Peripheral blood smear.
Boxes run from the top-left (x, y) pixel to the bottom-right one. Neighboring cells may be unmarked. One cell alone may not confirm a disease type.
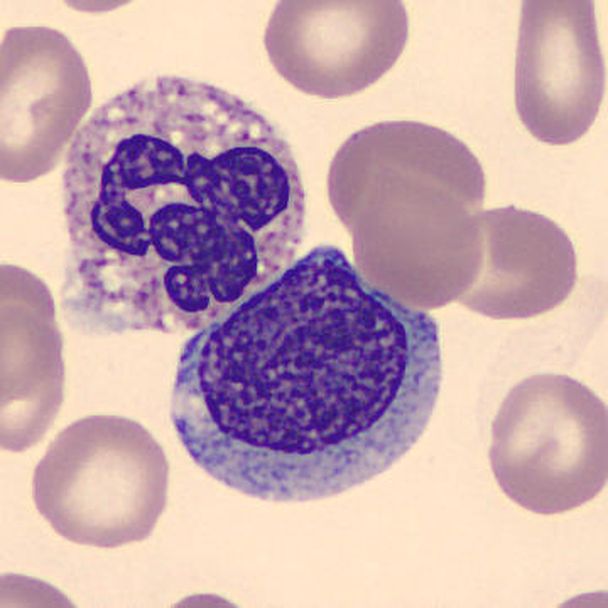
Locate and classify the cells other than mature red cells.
Neutrophil: (58, 68) to (306, 340)
Monocyte: (154, 268) to (450, 484)